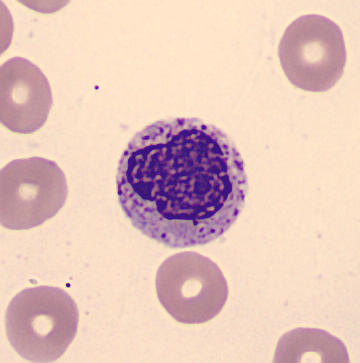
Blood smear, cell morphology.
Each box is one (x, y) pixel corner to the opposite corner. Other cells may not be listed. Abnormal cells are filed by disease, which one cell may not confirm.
Metamyelocyte: (113, 114) to (251, 250)